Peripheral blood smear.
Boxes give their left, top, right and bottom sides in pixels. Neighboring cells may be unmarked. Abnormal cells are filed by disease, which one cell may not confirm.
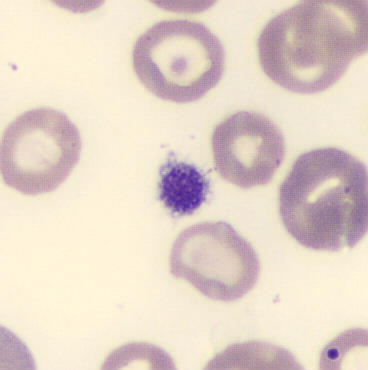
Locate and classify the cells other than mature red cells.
Giant platelet: left=145, top=147, right=203, bottom=219